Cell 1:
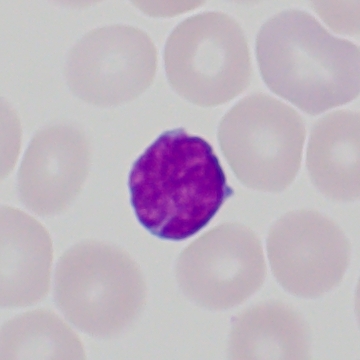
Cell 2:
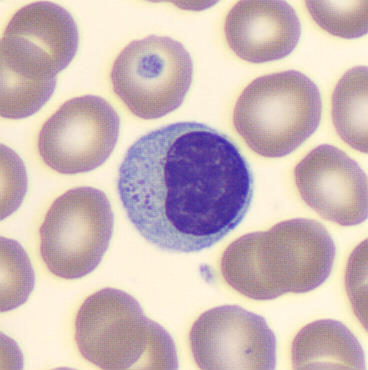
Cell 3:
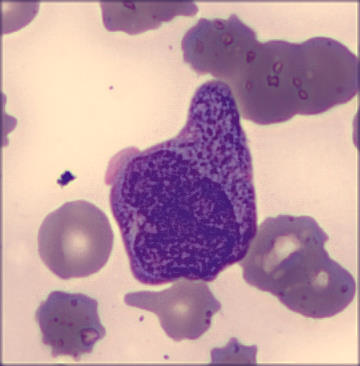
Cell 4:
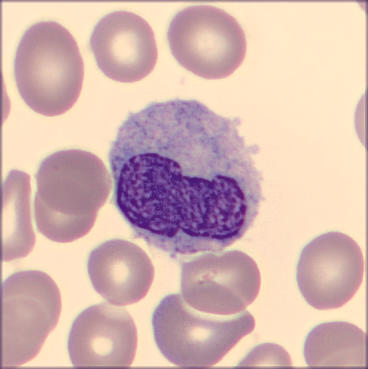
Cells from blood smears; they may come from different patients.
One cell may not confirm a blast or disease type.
Cell 1: follicular lymphoma cell
Cell 2: large granular lymphocyte
Cell 3: acute promyelocytic leukemia (AML-M3) cell
Cell 4: monocyte